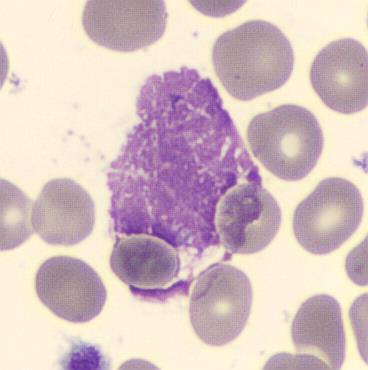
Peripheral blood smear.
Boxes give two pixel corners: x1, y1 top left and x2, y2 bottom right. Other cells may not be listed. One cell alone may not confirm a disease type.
Lysed cell: x1=104 y1=65 x2=265 y2=301